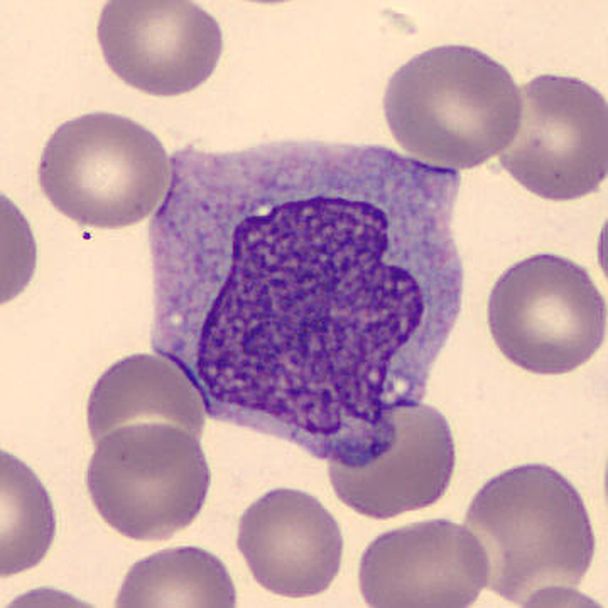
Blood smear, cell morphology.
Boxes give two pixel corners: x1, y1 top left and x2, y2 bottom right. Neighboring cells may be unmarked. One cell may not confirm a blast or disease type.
Monocyte: x1=146 y1=131 x2=468 y2=467